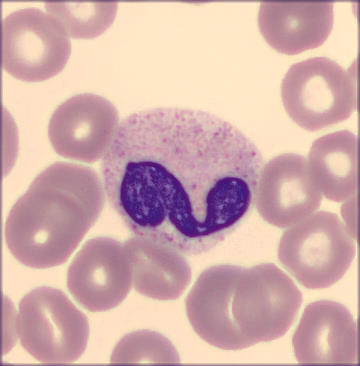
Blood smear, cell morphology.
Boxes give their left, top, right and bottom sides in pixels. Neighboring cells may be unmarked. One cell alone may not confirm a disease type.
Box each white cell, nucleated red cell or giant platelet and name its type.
Neutrophil: left=102, top=103, right=261, bottom=256